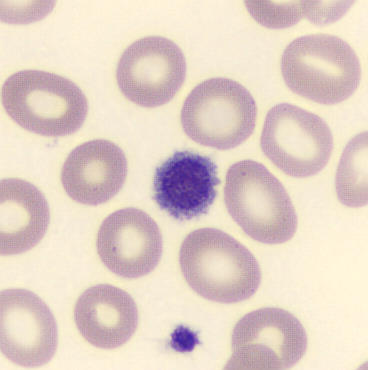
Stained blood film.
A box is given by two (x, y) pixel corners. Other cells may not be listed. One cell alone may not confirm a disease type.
Giant platelet: (151, 147)-(220, 222)